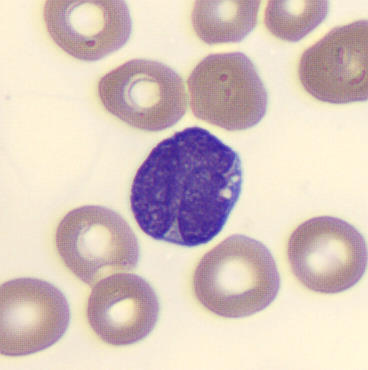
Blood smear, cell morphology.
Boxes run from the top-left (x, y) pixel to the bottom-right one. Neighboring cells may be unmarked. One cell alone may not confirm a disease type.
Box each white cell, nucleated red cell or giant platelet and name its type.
Undifferentiated blast: (127, 123) to (248, 251)